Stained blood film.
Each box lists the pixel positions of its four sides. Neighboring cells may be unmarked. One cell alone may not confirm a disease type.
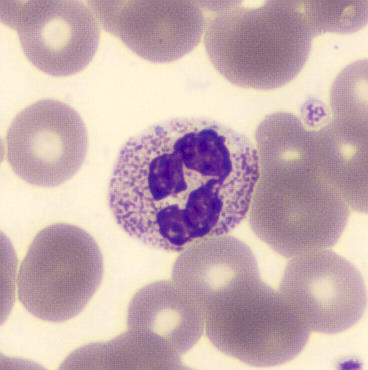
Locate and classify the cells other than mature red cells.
Neutrophil: left=105, top=114, right=258, bottom=254